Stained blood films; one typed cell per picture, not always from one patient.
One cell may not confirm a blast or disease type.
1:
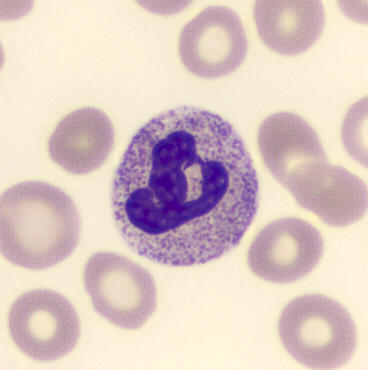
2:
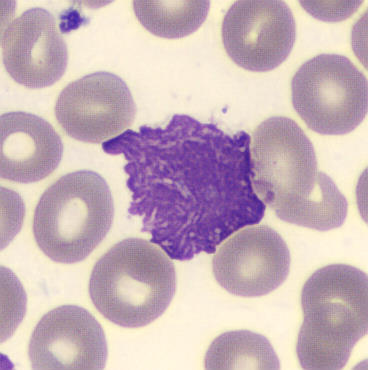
1: neutrophil
2: lysed cell